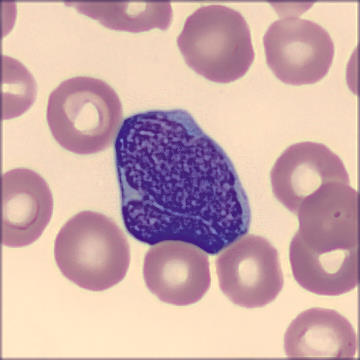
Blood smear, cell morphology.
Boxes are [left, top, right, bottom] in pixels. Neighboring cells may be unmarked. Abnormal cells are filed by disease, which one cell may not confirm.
Undifferentiated blast: [112, 106, 252, 257]